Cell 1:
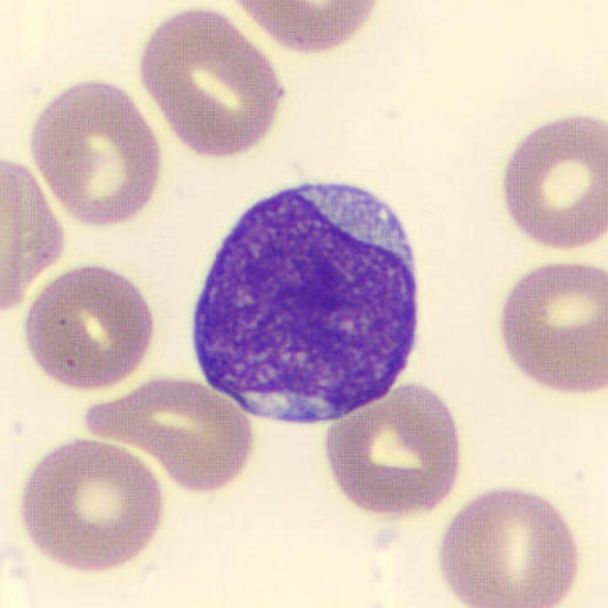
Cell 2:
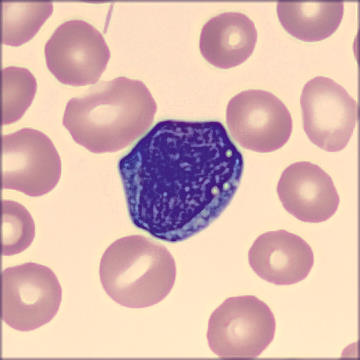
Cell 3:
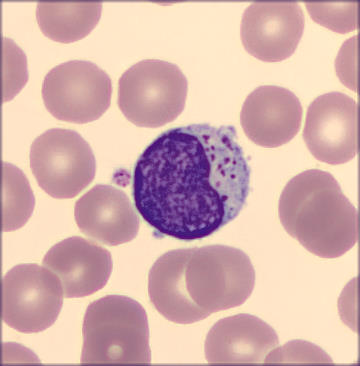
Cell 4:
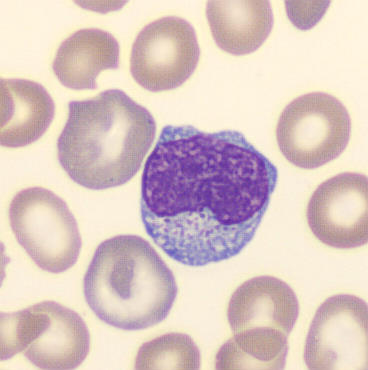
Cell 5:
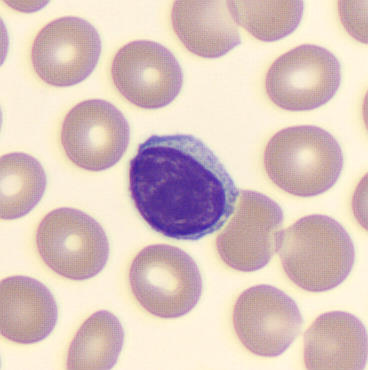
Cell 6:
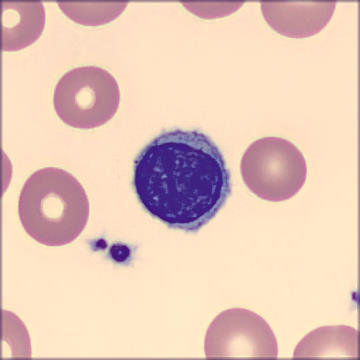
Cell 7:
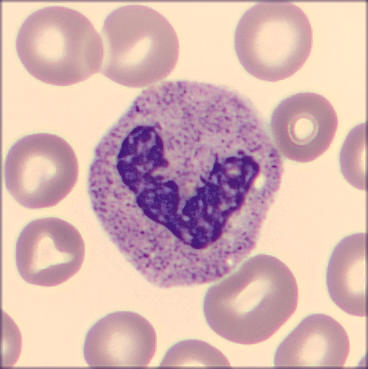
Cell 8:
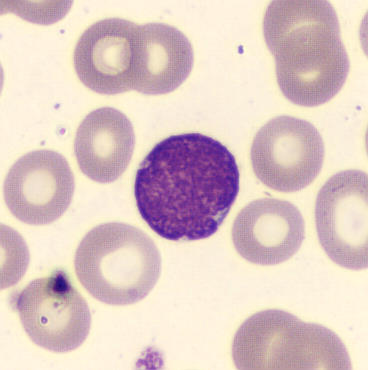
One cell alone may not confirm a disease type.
Stained blood films; one typed cell per picture, not always from one patient.
Cell 1: myeloblast
Cell 2: lymphoblast
Cell 3: large granular lymphocyte
Cell 4: hyperbasophilic/activated lymphocyte
Cell 5: chronic lymphocytic leukemia cell
Cell 6: chronic lymphocytic leukemia cell
Cell 7: neutrophil
Cell 8: mantle cell lymphoma cell